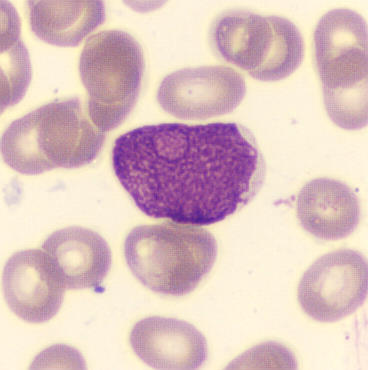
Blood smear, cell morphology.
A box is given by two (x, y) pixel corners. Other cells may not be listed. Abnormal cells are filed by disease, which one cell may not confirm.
Lymphoblast: (107, 114)-(269, 229)